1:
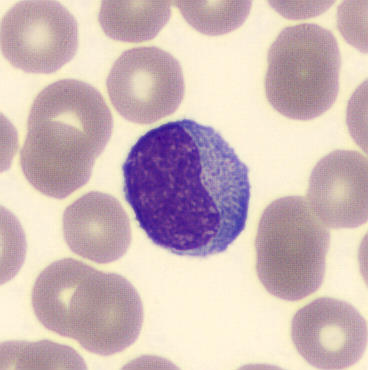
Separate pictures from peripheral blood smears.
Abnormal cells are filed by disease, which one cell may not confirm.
Hyperbasophilic/activated lymphocyte.
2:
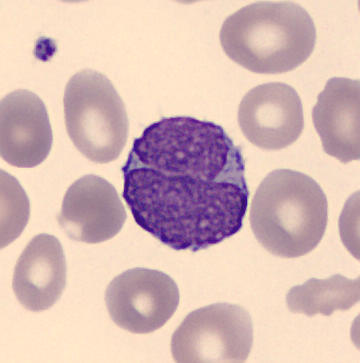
Mantle cell lymphoma cell.
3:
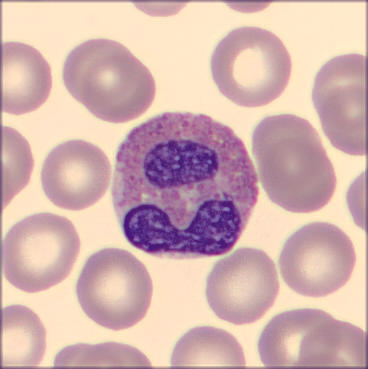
Eosinophil.
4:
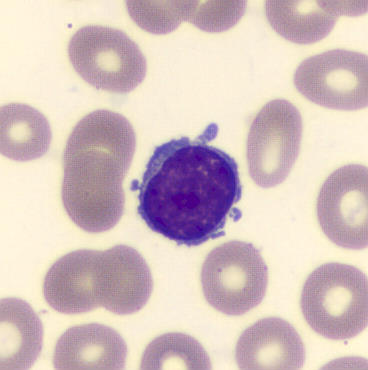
Lymphocyte.
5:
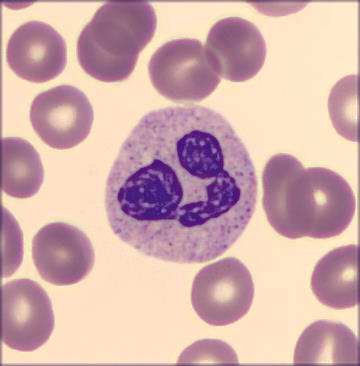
Neutrophil.
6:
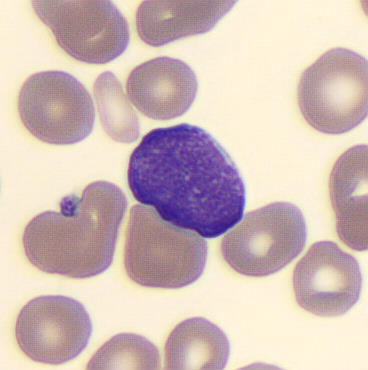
Undifferentiated blast.
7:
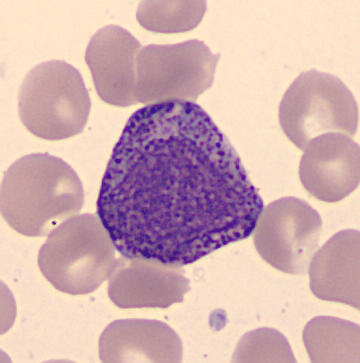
Promyelocyte.
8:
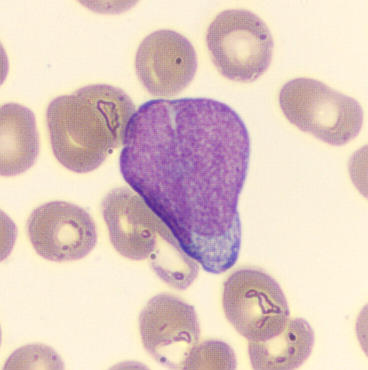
Acute promyelocytic leukemia (AML-M3) cell.